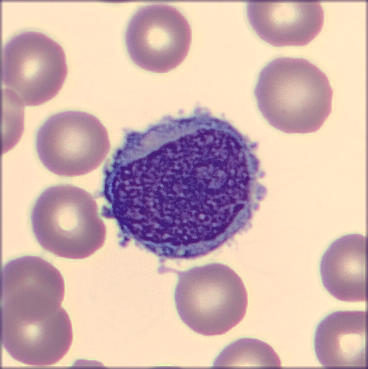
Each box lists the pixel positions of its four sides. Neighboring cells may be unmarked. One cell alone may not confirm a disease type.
Blood smear, cell morphology.
Lymphoblast: left=98, top=105, right=264, bottom=273